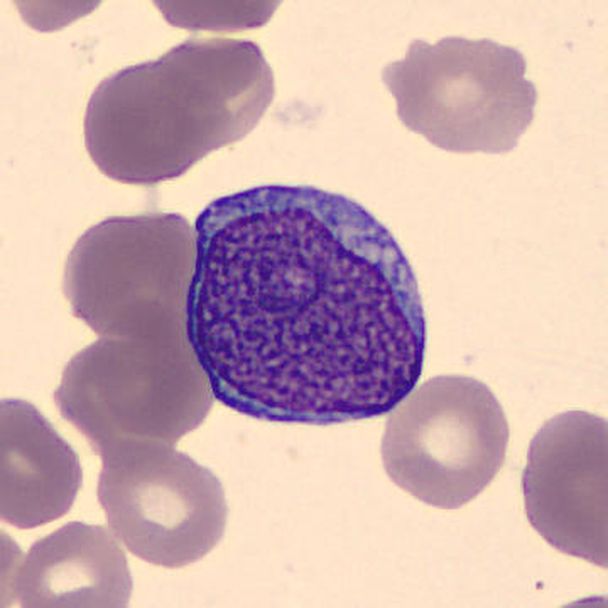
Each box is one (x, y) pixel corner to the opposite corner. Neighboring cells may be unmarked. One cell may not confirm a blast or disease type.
Microscope photo of a blood film.
Myeloblast: (184, 179) to (433, 429)